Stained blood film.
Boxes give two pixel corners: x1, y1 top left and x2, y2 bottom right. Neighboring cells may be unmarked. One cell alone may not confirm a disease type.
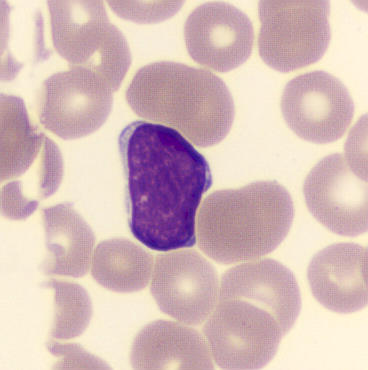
x1=116 y1=120 x2=212 y2=251: follicular lymphoma cell